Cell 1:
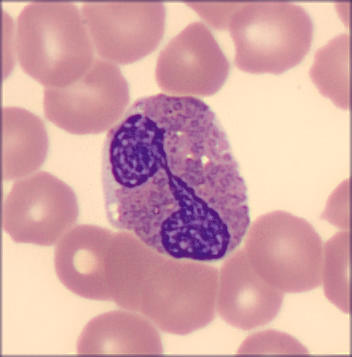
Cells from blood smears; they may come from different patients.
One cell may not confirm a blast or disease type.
Eosinophil.
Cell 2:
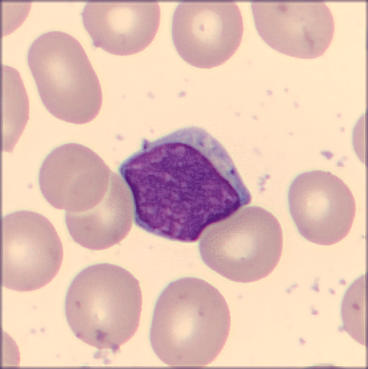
Lymphocyte.
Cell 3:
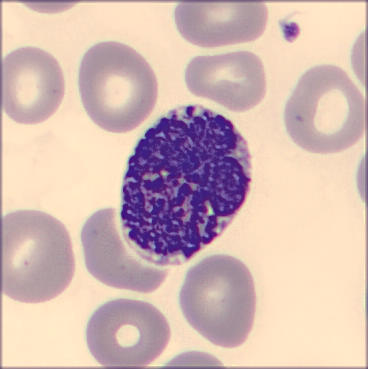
Basophil.